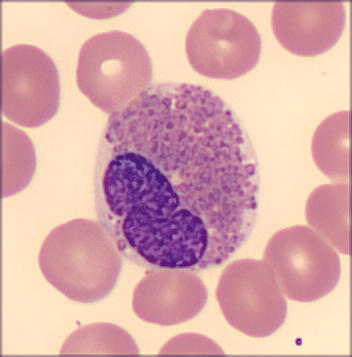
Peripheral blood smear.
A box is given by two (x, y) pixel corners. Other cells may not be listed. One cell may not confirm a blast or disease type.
Eosinophil: (92, 79)-(263, 273)